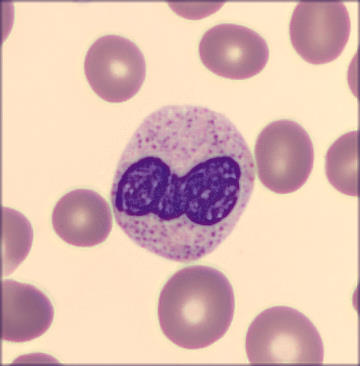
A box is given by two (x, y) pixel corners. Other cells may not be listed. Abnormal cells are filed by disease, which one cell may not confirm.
Blood smear, cell morphology.
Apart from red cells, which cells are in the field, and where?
Neutrophil: (109, 104)-(255, 264)